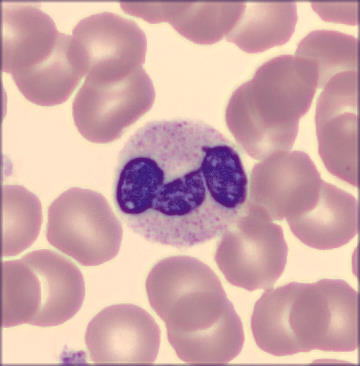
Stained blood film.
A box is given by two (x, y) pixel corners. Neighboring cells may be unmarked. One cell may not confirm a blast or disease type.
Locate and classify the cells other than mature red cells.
Neutrophil: (113, 116)-(246, 250)